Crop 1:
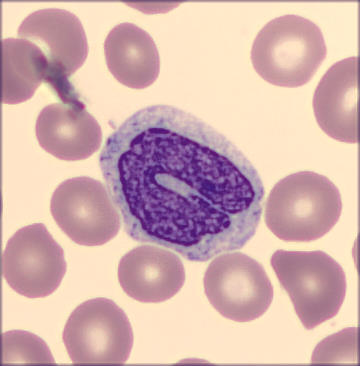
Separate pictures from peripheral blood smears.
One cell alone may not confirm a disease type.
Monocyte.
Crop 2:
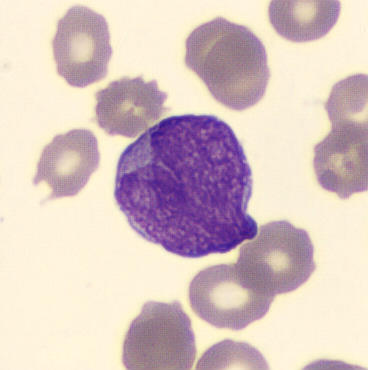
Acute promyelocytic leukemia (AML-M3) cell.
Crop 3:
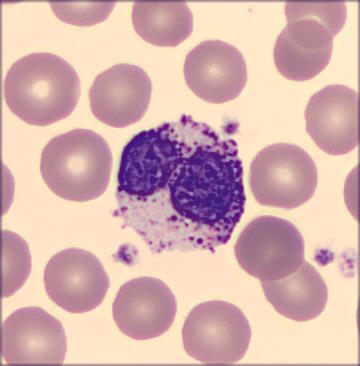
Basophil.
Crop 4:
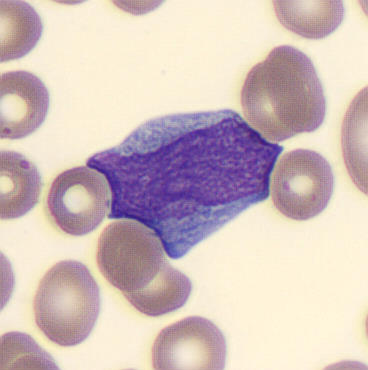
Myeloblast.